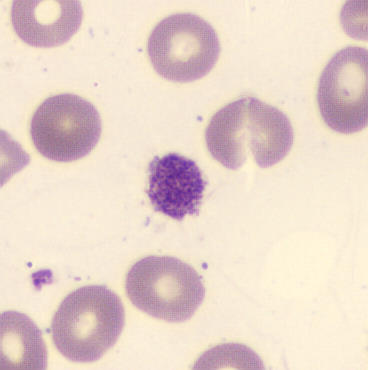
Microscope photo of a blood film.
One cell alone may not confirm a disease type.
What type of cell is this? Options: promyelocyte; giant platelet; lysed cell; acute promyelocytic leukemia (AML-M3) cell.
Giant platelet.